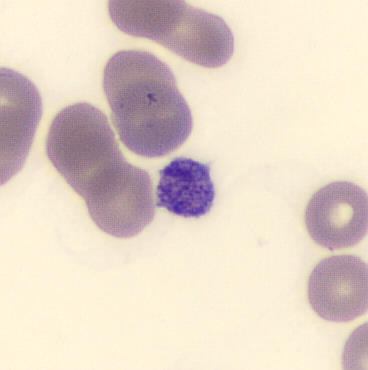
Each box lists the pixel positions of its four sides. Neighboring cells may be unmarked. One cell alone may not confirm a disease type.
Stained blood film.
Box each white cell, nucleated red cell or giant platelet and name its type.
Giant platelet: left=156, top=156, right=219, bottom=220